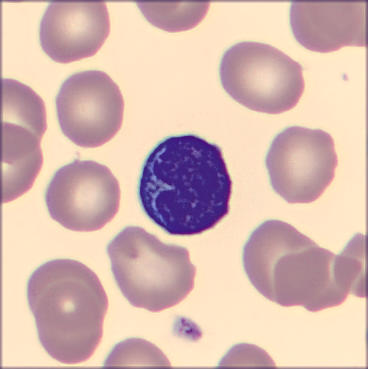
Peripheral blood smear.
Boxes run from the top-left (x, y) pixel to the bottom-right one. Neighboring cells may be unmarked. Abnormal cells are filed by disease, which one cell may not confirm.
Lymphocyte: (135, 132) to (233, 237)